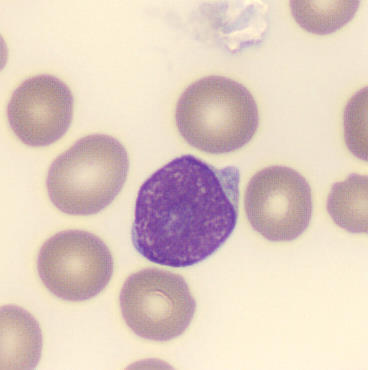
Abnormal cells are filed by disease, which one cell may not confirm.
Stained blood film.
This is an undifferentiated blast.